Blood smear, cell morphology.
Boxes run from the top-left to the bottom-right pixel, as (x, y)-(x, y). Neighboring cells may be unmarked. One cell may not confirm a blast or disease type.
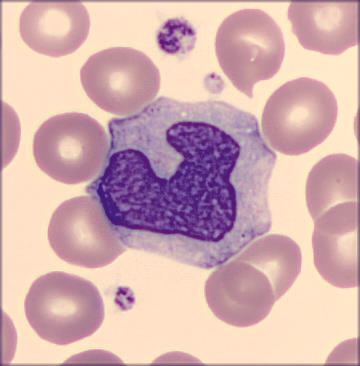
Monocyte: (84, 94)-(277, 272)